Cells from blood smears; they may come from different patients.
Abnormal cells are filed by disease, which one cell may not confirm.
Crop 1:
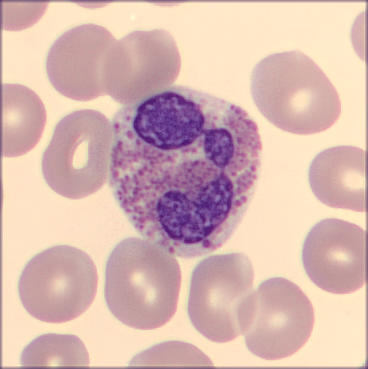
Eosinophil.
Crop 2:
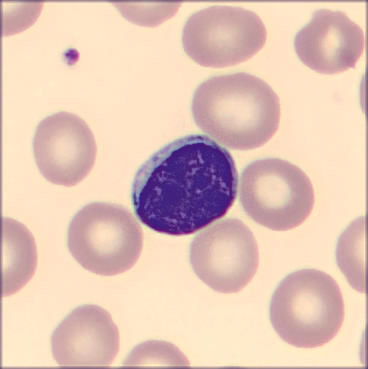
Chronic lymphocytic leukemia cell.